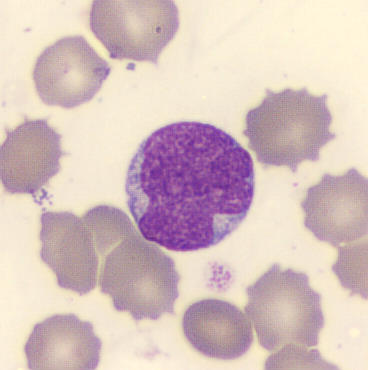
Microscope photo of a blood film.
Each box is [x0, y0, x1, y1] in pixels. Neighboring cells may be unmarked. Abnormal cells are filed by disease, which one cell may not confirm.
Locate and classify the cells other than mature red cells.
Undifferentiated blast: [123, 116, 259, 254]